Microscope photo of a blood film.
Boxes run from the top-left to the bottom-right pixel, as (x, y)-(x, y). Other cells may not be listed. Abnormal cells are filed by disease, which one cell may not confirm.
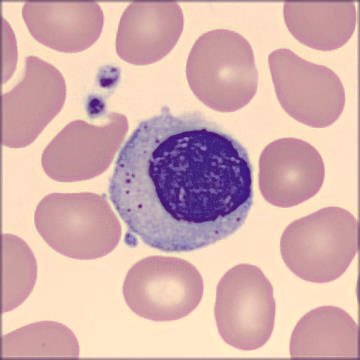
(108, 111)-(255, 255): large granular lymphocyte